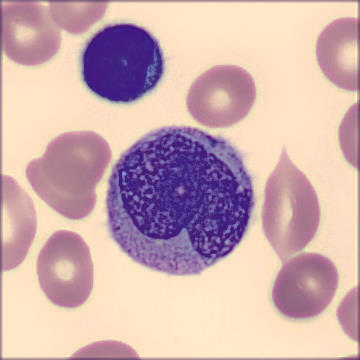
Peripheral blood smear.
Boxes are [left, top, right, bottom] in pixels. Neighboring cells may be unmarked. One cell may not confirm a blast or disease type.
[52, 14, 187, 99]: lymphocyte
[103, 124, 257, 277]: acute promyelocytic leukemia (AML-M3) cell